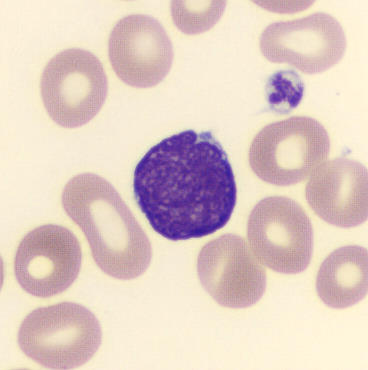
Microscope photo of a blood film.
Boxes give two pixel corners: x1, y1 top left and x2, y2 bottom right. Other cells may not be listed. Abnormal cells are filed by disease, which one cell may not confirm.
Mantle cell lymphoma cell: x1=132 y1=126 x2=238 y2=241